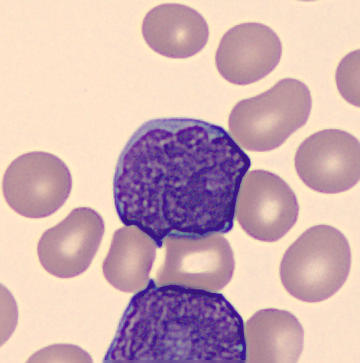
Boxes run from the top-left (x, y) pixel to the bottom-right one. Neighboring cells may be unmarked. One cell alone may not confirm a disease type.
Blood smear, cell morphology.
Lymphoblast: (89, 273) to (260, 353)
Lymphoblast: (111, 114) to (251, 246)